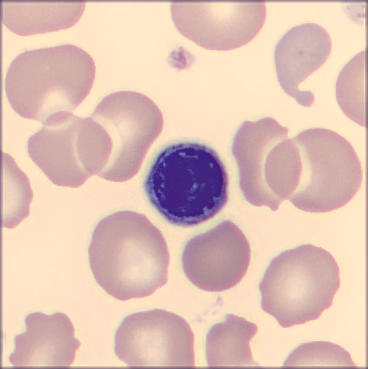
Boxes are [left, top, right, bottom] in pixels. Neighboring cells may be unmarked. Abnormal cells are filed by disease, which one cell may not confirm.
Stained blood film.
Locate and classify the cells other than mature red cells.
Erythroblast: [142, 138, 230, 226]